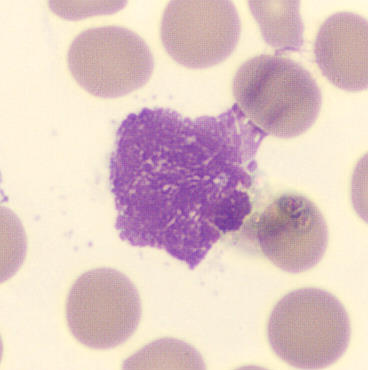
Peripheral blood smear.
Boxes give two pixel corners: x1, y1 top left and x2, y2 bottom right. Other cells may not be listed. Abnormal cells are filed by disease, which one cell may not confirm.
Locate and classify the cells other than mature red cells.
Lysed cell: x1=106 y1=105 x2=266 y2=269